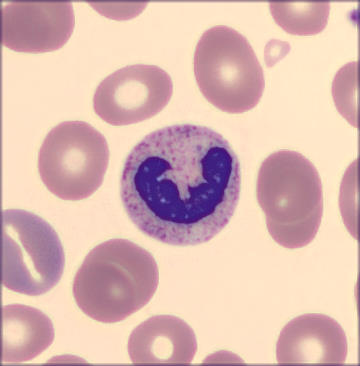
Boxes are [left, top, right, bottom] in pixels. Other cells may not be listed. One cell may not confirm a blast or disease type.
Blood smear, cell morphology.
Neutrophil: [118, 122, 242, 247]